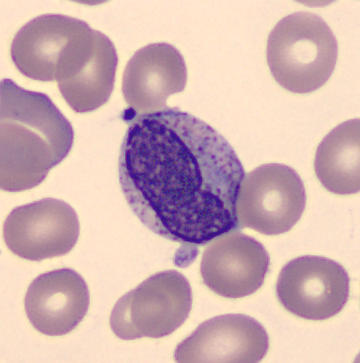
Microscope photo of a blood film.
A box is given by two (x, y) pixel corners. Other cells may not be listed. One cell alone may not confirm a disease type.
Metamyelocyte: (115, 104)-(246, 246)